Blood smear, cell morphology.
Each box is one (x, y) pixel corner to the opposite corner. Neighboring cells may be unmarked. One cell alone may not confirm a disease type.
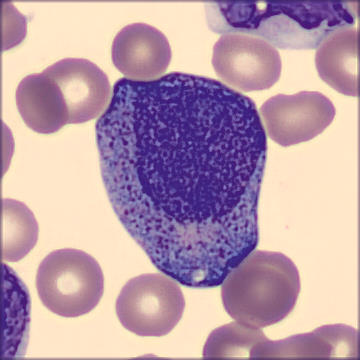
(93, 62) to (269, 288): acute promyelocytic leukemia (AML-M3) cell